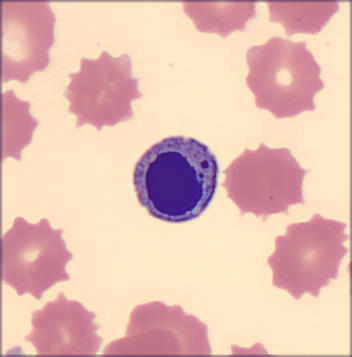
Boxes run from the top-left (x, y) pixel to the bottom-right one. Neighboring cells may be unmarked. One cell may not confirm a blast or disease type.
Stained blood film.
Erythroblast: (131, 133) to (219, 225)